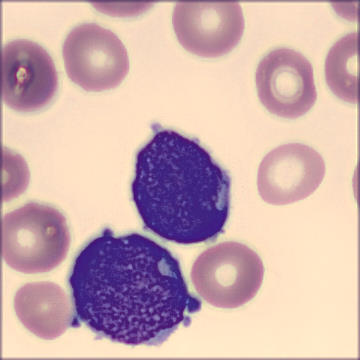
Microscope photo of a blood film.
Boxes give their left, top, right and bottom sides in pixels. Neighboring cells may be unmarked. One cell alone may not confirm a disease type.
left=66, top=227, right=197, bottom=349: undifferentiated blast
left=128, top=122, right=234, bottom=245: undifferentiated blast